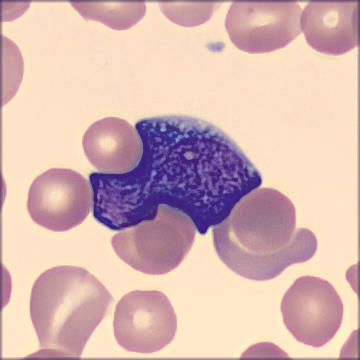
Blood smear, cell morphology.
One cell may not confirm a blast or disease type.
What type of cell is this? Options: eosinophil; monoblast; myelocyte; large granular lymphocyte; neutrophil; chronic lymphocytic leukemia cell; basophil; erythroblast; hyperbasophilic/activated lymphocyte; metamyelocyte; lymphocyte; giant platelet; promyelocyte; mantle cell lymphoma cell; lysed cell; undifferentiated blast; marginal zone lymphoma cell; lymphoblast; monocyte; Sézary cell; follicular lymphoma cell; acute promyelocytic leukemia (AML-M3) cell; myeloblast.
This is a lymphoblast.